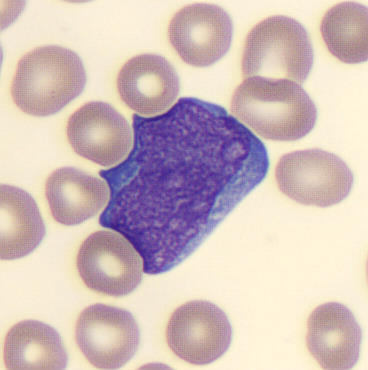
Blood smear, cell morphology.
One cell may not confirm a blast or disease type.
Undifferentiated blast.